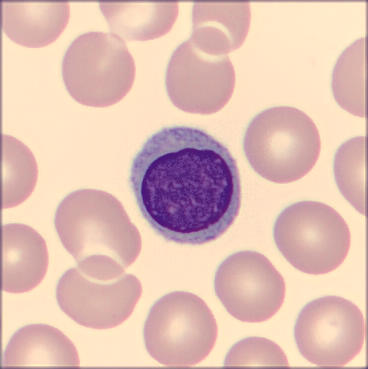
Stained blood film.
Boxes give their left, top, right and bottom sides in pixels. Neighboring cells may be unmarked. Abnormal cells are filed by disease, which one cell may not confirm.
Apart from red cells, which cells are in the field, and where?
Lymphocyte: left=129, top=123, right=242, bottom=247